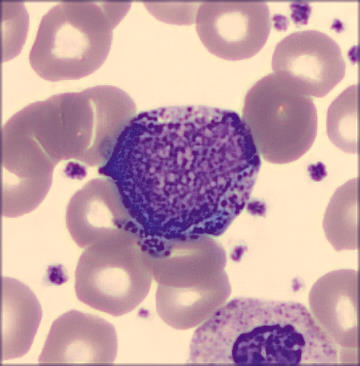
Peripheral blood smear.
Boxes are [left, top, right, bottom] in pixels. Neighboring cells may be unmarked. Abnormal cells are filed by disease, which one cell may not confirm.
[99, 102, 259, 245]: myelocyte